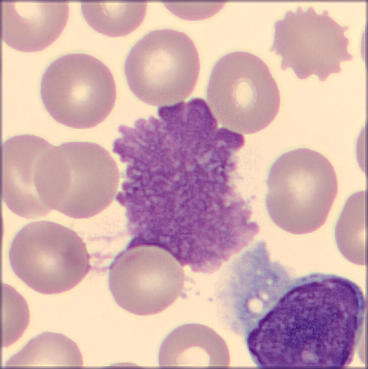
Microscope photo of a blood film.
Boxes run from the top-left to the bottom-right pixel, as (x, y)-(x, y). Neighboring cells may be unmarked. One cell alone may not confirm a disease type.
Lysed cell: (112, 100)-(258, 273)
Marginal zone lymphoma cell: (231, 256)-(357, 360)